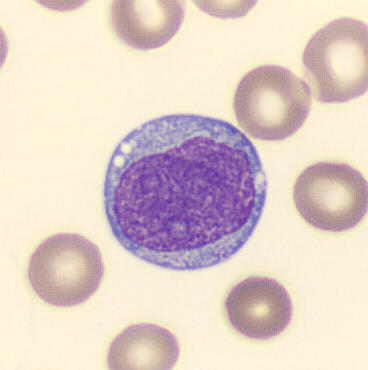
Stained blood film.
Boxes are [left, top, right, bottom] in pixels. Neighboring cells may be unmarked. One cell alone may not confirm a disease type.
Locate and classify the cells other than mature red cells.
Monoblast: [99, 108, 271, 273]